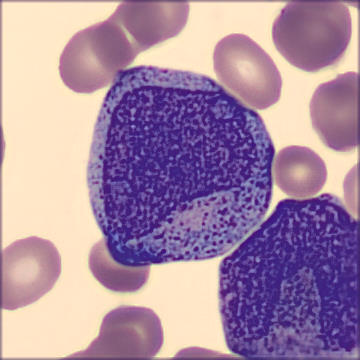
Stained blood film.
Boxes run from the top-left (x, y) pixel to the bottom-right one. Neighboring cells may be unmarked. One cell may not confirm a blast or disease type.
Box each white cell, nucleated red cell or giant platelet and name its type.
Acute promyelocytic leukemia (AML-M3) cell: (85, 64) to (272, 263)
Acute promyelocytic leukemia (AML-M3) cell: (223, 187) to (346, 355)